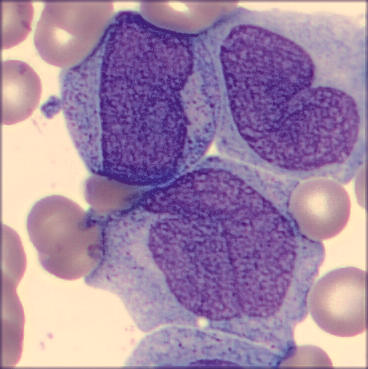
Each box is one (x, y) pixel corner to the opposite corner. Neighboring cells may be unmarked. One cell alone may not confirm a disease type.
Blood smear, cell morphology.
(57, 10) to (219, 189): monoblast
(97, 188) to (335, 369): monocyte
(195, 5) to (364, 187): monoblast
3 cells are marked: monoblast (2) and monocyte (1).